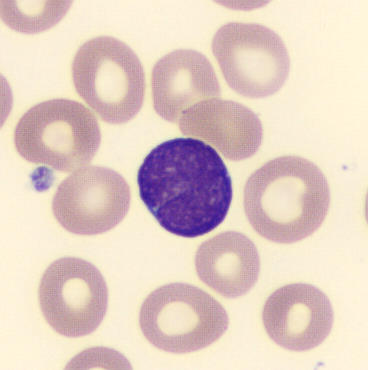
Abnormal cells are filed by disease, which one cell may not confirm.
Stained blood film.
Cell type: mantle cell lymphoma cell.